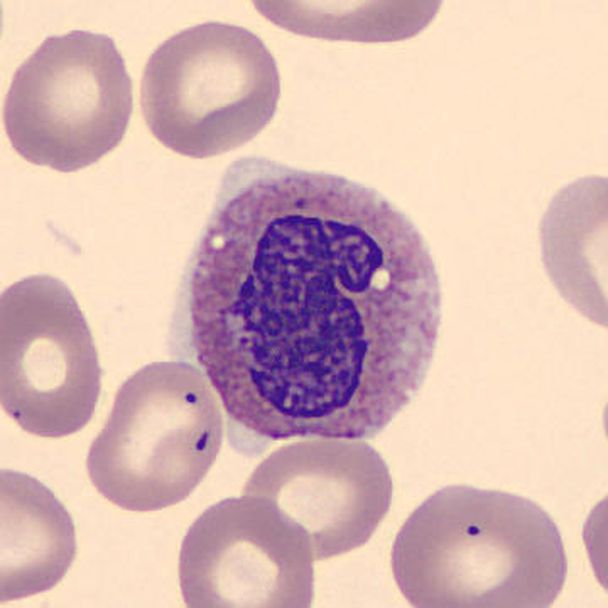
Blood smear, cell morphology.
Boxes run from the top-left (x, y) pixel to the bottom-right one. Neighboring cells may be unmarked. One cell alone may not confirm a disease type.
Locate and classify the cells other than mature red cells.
Eosinophil: (173, 161) to (445, 450)